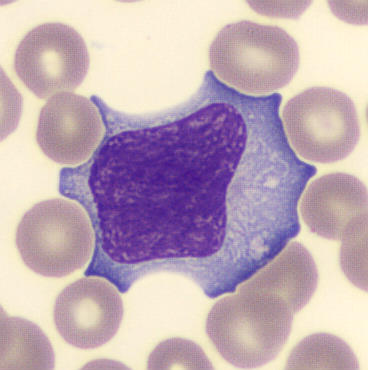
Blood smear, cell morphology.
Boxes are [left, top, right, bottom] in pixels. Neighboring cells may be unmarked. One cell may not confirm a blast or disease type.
Hyperbasophilic/activated lymphocyte: [64, 70, 313, 299]